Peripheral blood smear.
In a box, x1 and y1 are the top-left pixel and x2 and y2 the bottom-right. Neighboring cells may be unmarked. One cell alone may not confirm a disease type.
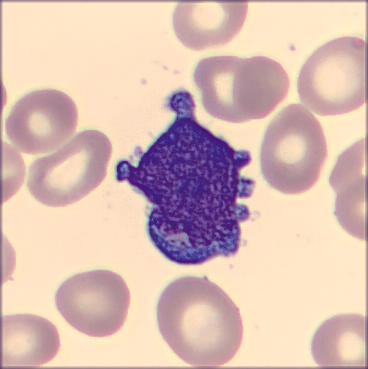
Acute promyelocytic leukemia (AML-M3) cell: x1=114 y1=114 x2=254 y2=268